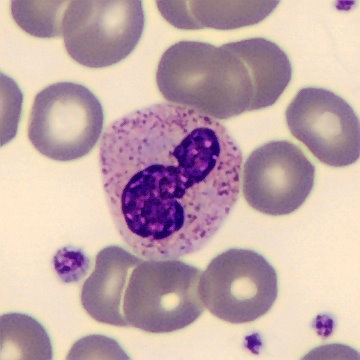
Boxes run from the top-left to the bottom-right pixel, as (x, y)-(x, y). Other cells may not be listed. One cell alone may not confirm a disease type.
Peripheral blood smear.
Neutrophil: (97, 100)-(243, 263)